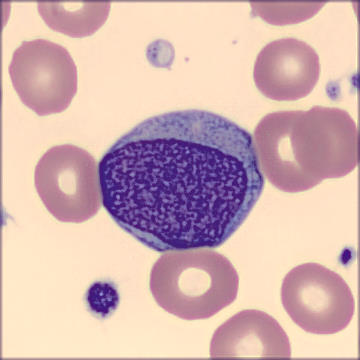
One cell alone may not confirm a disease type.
Peripheral blood smear.
The cell is a myeloblast.